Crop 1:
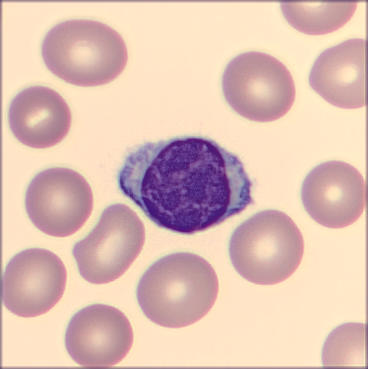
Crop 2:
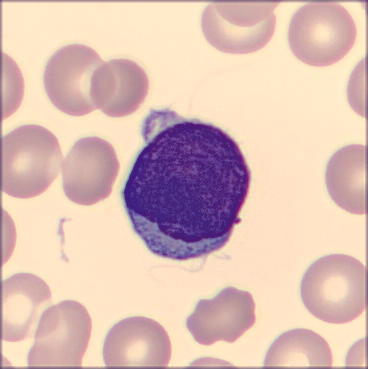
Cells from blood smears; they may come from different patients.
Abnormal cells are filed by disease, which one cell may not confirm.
Crop 1: lymphocyte
Crop 2: Sézary cell